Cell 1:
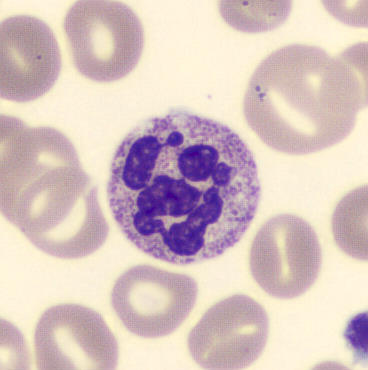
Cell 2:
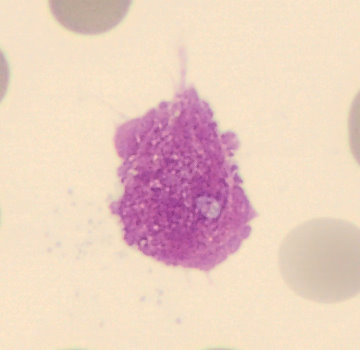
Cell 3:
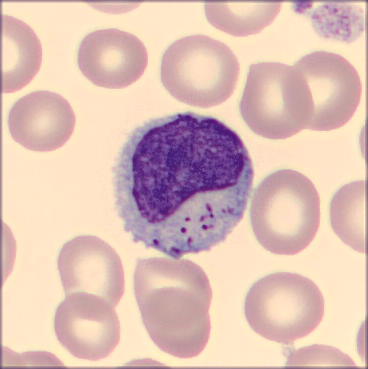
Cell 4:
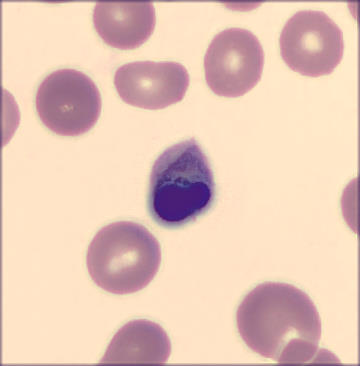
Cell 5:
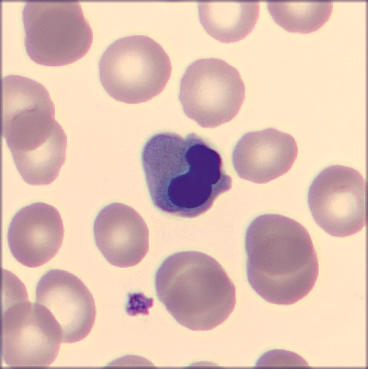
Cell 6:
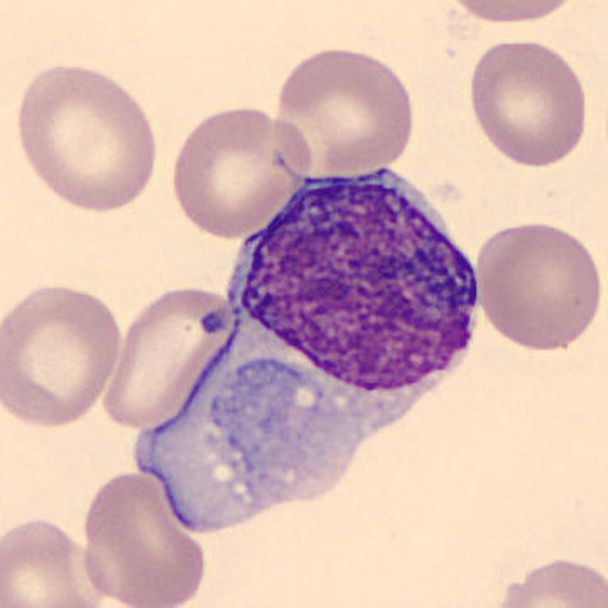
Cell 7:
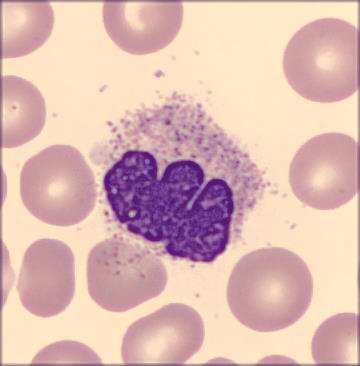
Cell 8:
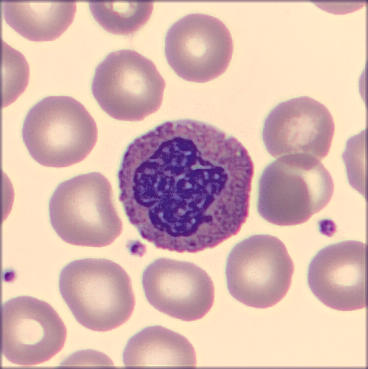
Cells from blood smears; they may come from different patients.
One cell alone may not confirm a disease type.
Cell 1: neutrophil
Cell 2: lysed cell
Cell 3: large granular lymphocyte
Cell 4: erythroblast
Cell 5: erythroblast
Cell 6: myeloblast
Cell 7: lysed cell
Cell 8: eosinophil